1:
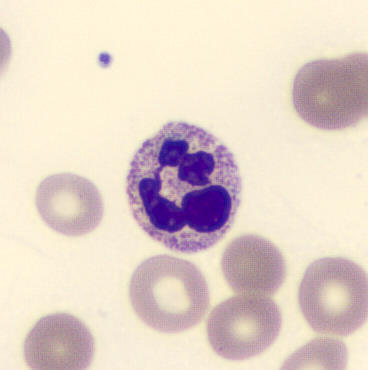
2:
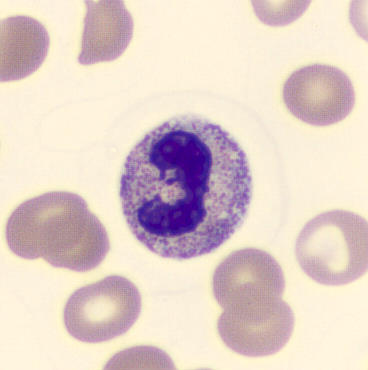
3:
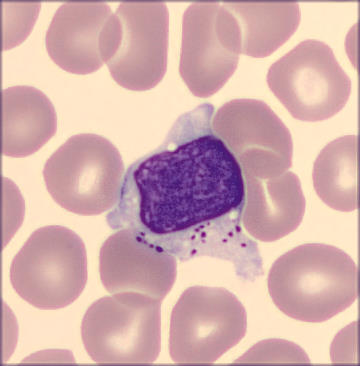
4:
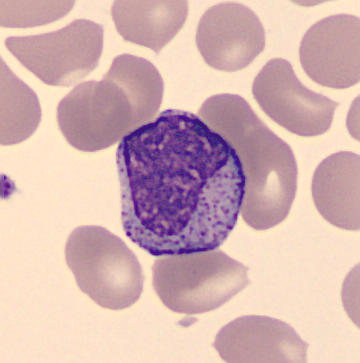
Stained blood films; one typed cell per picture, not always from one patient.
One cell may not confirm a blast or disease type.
1: neutrophil
2: neutrophil
3: large granular lymphocyte
4: myelocyte